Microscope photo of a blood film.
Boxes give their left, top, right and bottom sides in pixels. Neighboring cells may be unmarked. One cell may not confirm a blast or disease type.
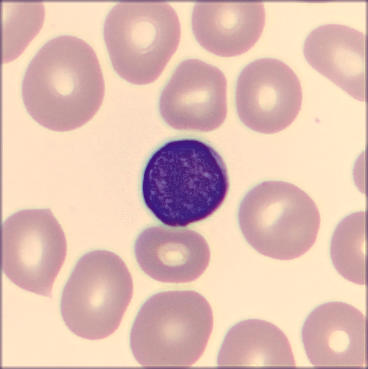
Lymphocyte: left=137, top=136, right=230, bottom=226